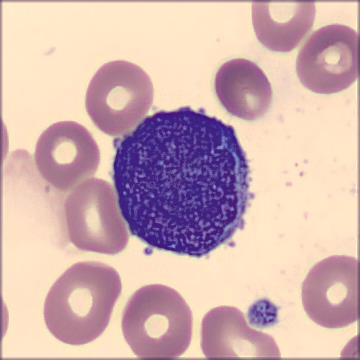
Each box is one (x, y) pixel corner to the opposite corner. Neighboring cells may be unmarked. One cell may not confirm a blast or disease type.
Microscope photo of a blood film.
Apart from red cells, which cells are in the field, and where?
Acute promyelocytic leukemia (AML-M3) cell: (110, 105) to (253, 258)